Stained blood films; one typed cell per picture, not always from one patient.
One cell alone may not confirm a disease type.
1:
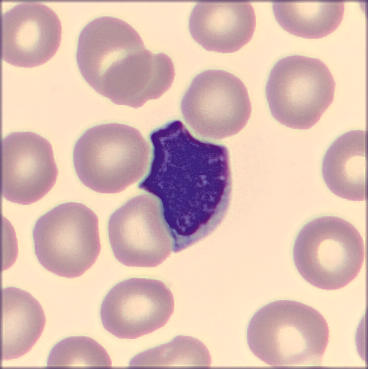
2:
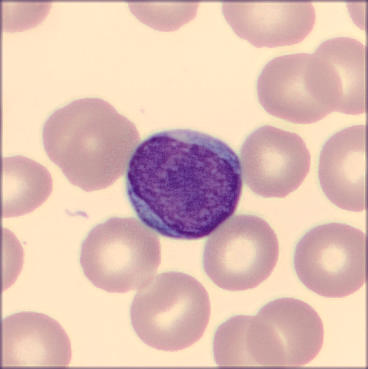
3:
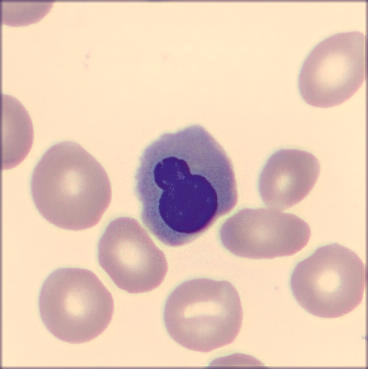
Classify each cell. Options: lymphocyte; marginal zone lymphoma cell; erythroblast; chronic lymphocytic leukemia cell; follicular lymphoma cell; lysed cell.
1: chronic lymphocytic leukemia cell
2: lymphocyte
3: erythroblast